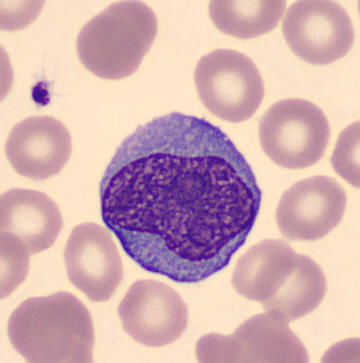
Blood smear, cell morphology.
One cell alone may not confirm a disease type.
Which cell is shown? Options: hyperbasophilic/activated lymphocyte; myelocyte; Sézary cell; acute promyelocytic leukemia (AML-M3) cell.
Hyperbasophilic/activated lymphocyte.